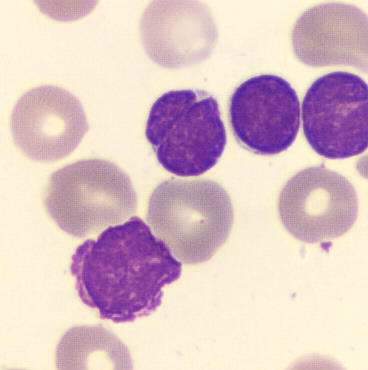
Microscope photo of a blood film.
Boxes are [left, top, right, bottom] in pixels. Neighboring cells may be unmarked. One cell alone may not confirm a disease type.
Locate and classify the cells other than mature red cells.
Lysed cell: [66, 227, 194, 314]
Follicular lymphoma cell: [142, 84, 228, 177]
Follicular lymphoma cell: [226, 72, 300, 156]
Follicular lymphoma cell: [300, 69, 367, 158]
4 cells are marked: follicular lymphoma cell (3) and lysed cell (1).